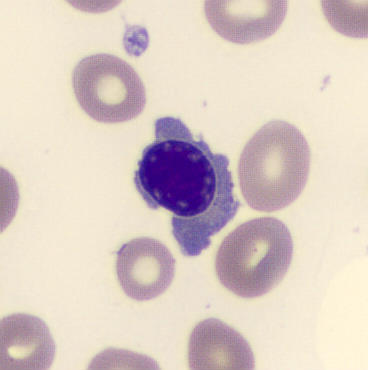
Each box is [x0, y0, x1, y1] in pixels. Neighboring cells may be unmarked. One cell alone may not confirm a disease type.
Peripheral blood smear.
Erythroblast: [133, 115, 239, 256]